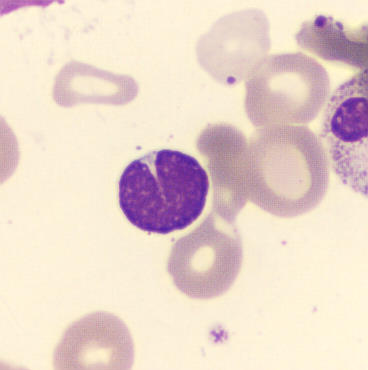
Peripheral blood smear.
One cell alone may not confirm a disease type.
Classified as a follicular lymphoma cell.